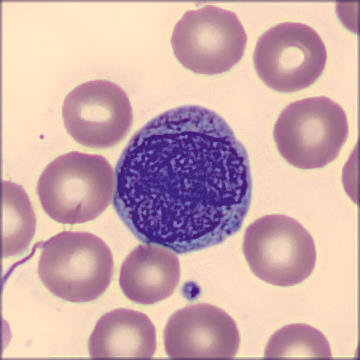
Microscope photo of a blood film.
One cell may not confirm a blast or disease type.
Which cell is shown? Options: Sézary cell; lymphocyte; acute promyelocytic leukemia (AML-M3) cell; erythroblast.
This is an acute promyelocytic leukemia (AML-M3) cell.